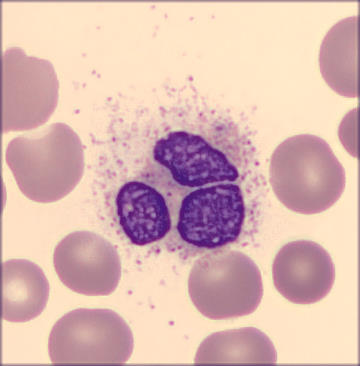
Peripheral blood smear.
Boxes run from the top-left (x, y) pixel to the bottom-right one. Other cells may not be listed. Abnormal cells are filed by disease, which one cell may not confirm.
(118, 115) to (263, 260): lysed cell